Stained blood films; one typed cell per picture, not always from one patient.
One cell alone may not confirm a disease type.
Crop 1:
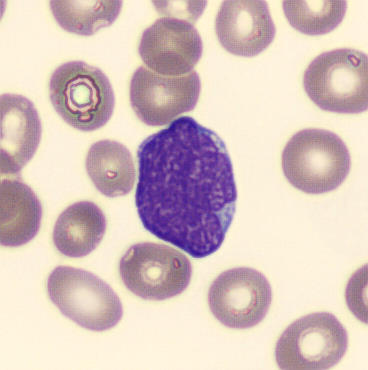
Lymphoblast.
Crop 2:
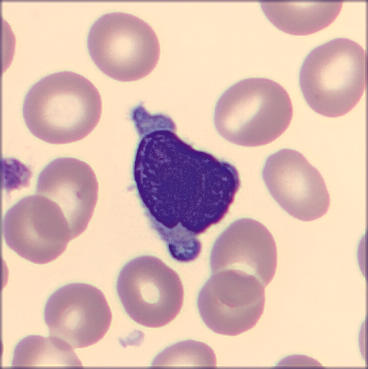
Sézary cell.
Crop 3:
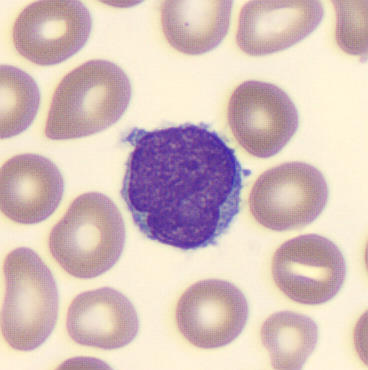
Mantle cell lymphoma cell.
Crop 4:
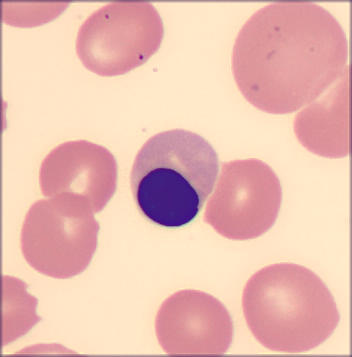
Erythroblast.